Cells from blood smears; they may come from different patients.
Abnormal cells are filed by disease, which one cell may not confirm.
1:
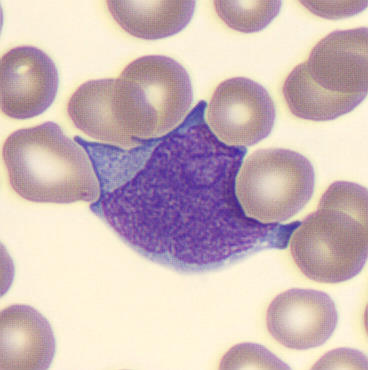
Myeloblast.
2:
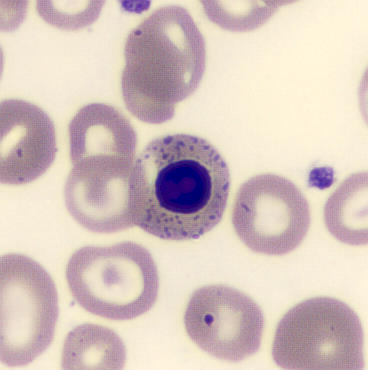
Erythroblast.
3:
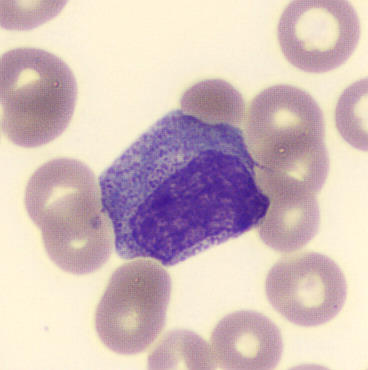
Promyelocyte.
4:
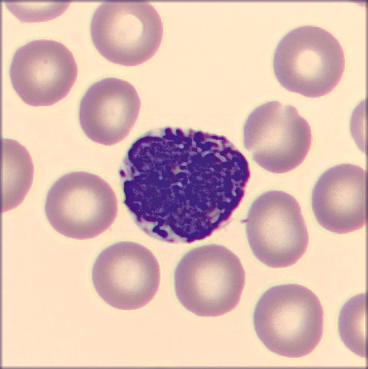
Basophil.
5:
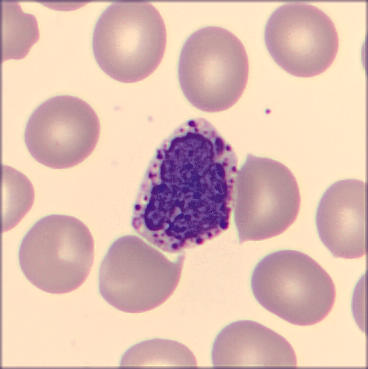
Basophil.
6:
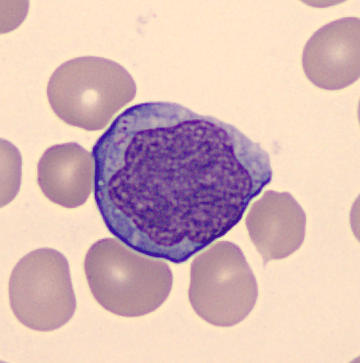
Hyperbasophilic/activated lymphocyte.